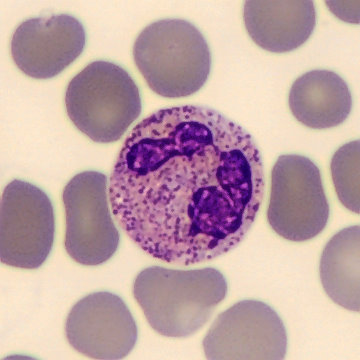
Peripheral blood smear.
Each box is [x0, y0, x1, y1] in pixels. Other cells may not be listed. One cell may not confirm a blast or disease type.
Neutrophil: [106, 100, 269, 267]